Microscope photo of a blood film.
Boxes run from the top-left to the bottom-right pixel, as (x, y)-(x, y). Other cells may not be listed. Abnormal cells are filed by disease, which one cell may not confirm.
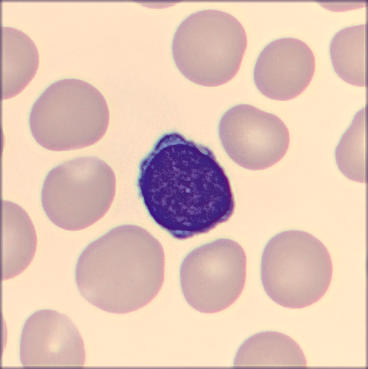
(135, 129)-(234, 239): chronic lymphocytic leukemia cell